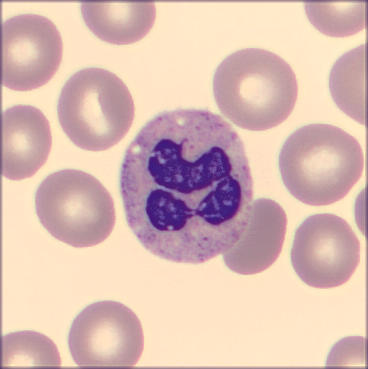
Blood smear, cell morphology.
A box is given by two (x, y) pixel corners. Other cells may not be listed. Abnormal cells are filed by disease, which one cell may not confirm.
Neutrophil: (117, 107)-(256, 265)